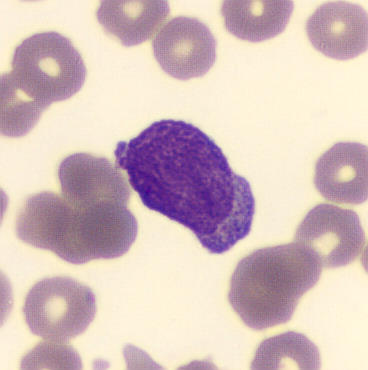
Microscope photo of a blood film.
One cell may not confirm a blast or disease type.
Cell type: acute promyelocytic leukemia (AML-M3) cell.